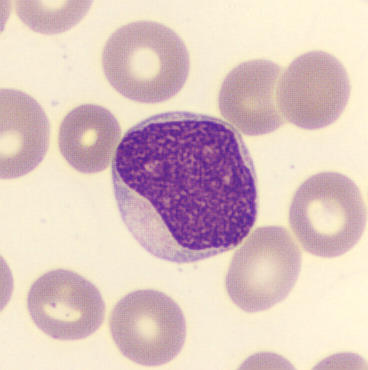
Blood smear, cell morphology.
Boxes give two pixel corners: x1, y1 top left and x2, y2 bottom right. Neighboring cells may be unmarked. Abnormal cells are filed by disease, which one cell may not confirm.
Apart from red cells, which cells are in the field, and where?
Myeloblast: x1=110 y1=108 x2=260 y2=265